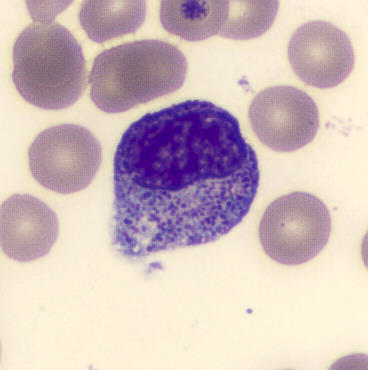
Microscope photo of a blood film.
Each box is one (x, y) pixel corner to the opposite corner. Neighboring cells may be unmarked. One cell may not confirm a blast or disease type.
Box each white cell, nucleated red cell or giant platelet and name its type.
Myelocyte: (107, 97) to (262, 261)